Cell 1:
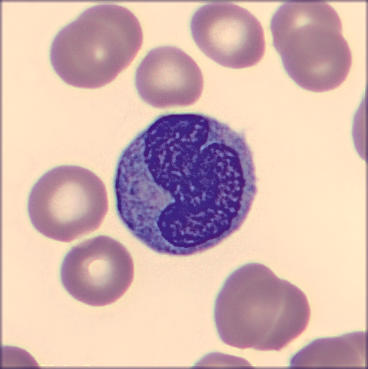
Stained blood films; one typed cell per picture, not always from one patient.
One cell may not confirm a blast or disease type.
Monocyte.
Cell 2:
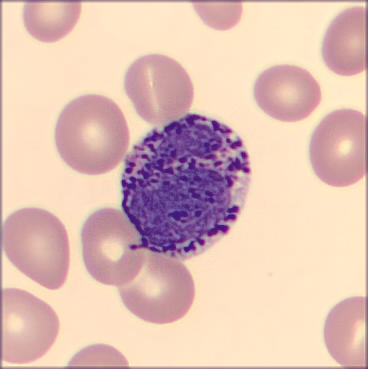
Basophil.
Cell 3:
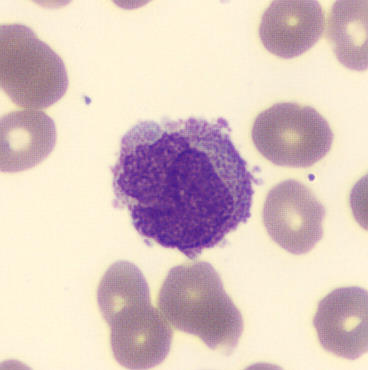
Acute promyelocytic leukemia (AML-M3) cell.
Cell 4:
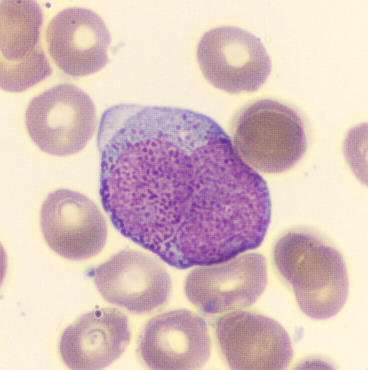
Acute promyelocytic leukemia (AML-M3) cell.